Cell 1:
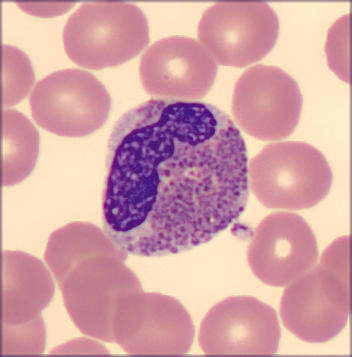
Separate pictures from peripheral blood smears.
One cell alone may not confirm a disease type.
Eosinophil.
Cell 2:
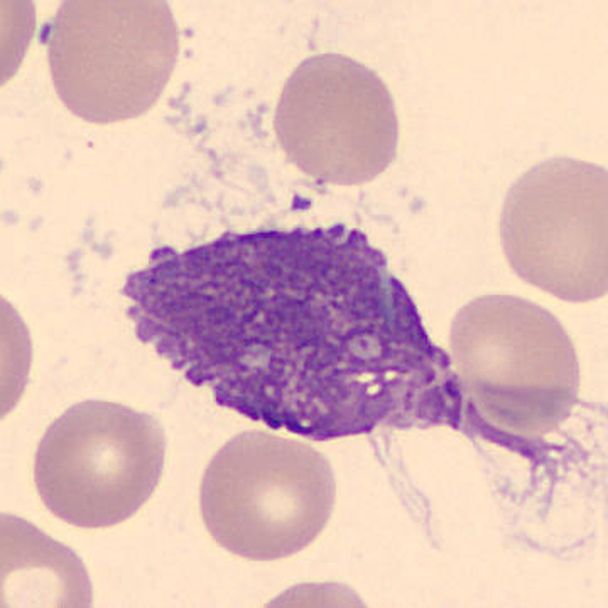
Lysed cell.
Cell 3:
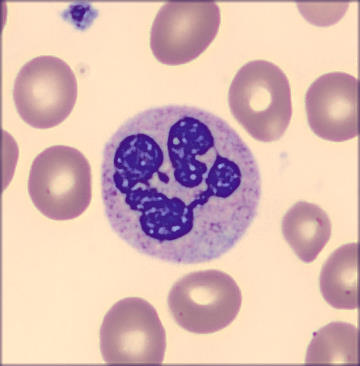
Neutrophil.
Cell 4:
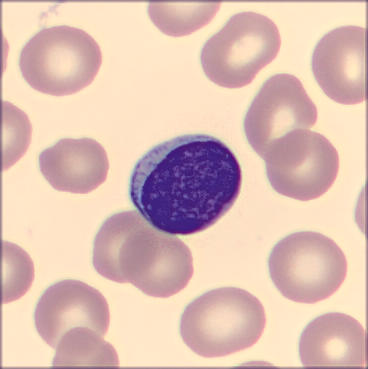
Chronic lymphocytic leukemia cell.